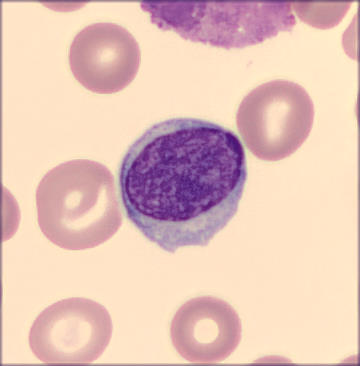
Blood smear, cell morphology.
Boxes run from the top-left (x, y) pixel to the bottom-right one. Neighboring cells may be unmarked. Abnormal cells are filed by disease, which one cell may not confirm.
Chronic lymphocytic leukemia cell: (117, 115) to (249, 254)
Lysed cell: (148, 0) to (295, 76)